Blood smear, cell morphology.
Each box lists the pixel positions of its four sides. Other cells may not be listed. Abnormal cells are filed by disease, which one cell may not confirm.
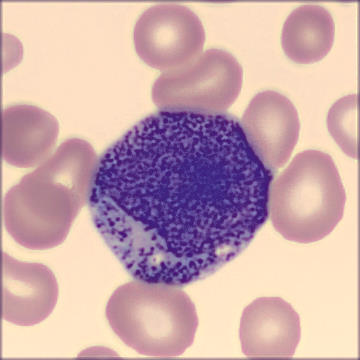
left=85, top=101, right=270, bottom=287: promyelocyte